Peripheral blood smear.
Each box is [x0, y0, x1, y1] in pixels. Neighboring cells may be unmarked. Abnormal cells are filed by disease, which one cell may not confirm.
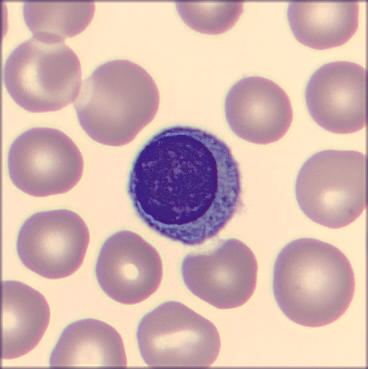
Lymphocyte: [126, 123, 243, 247]